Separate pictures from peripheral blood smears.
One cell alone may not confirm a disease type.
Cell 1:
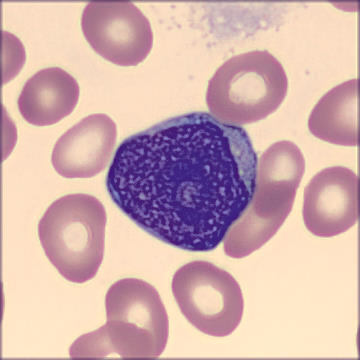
Undifferentiated blast.
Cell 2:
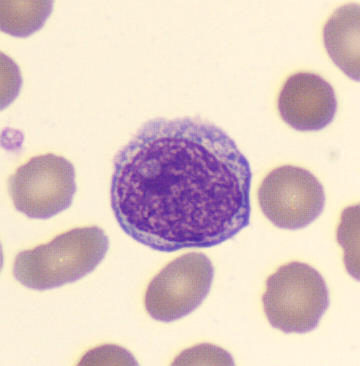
Large granular lymphocyte.